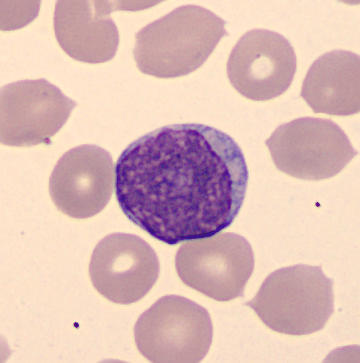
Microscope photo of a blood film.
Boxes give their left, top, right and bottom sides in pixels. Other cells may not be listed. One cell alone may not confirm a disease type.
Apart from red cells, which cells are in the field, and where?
Mantle cell lymphoma cell: left=113, top=120, right=250, bottom=246